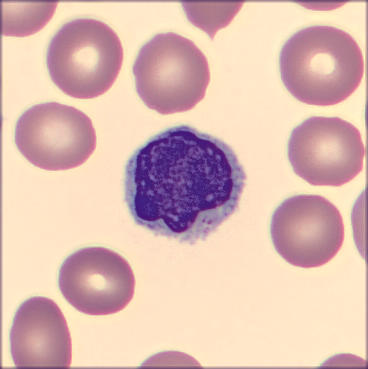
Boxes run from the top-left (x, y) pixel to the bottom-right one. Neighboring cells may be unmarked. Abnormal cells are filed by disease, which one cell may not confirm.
Microscope photo of a blood film.
Lymphocyte: (122, 123) to (247, 244)